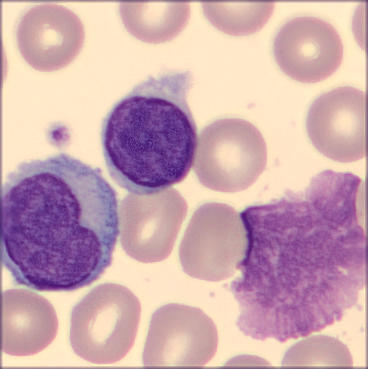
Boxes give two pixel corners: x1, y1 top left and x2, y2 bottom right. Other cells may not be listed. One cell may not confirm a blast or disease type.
Peripheral blood smear.
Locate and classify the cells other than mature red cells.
3 cells are marked: chronic lymphocytic leukemia cell (2) and lysed cell (1).
Chronic lymphocytic leukemia cell: x1=2 y1=154 x2=118 y2=294
Chronic lymphocytic leukemia cell: x1=99 y1=69 x2=199 y2=194
Lysed cell: x1=231 y1=164 x2=362 y2=326